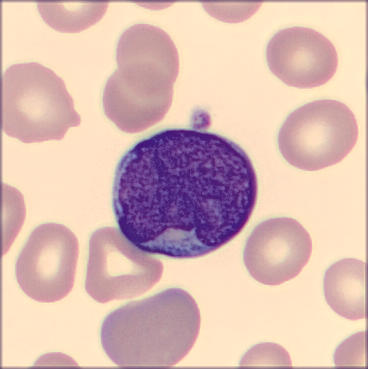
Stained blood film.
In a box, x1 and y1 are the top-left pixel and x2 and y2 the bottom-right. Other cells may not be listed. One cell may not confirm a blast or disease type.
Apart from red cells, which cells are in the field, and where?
Lymphoblast: x1=108 y1=125 x2=258 y2=261